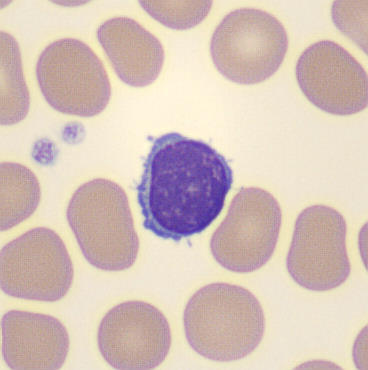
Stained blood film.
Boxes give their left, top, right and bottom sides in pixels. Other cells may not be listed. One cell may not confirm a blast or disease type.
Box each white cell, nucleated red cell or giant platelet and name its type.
Chronic lymphocytic leukemia cell: left=135, top=129, right=234, bottom=241